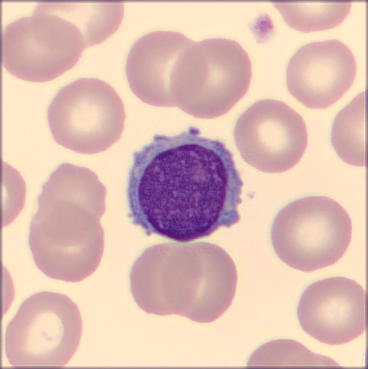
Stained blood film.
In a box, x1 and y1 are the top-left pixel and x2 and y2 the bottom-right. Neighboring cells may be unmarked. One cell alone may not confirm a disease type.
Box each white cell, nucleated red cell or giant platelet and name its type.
Lymphocyte: x1=126 y1=126 x2=243 y2=243